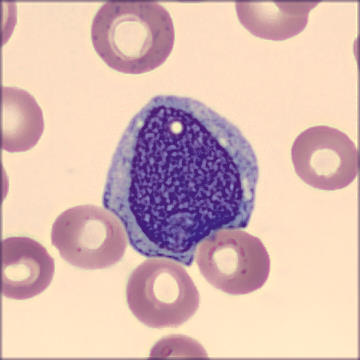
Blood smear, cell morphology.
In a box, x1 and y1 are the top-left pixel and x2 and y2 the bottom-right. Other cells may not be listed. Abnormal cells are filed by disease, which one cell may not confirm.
Undifferentiated blast: x1=102 y1=94 x2=260 y2=266